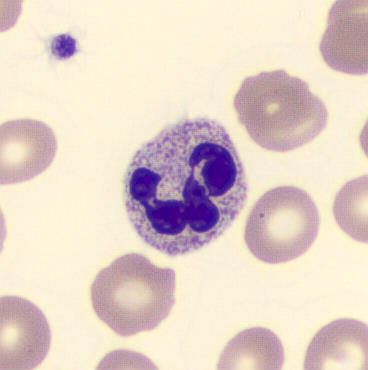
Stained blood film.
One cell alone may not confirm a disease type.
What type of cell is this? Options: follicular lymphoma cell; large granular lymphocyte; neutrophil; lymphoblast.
Neutrophil.